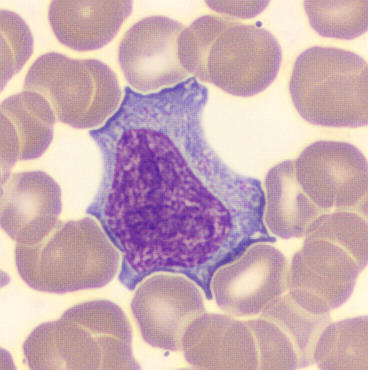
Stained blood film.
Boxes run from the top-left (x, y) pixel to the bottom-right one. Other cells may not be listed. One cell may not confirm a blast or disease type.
Hyperbasophilic/activated lymphocyte: (86, 69) to (267, 297)